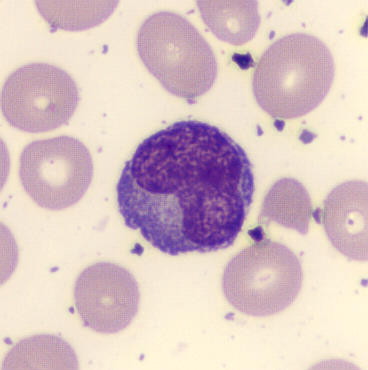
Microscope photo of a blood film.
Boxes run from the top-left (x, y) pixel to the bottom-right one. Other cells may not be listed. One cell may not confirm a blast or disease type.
Lymphoblast: (114, 118) to (257, 258)